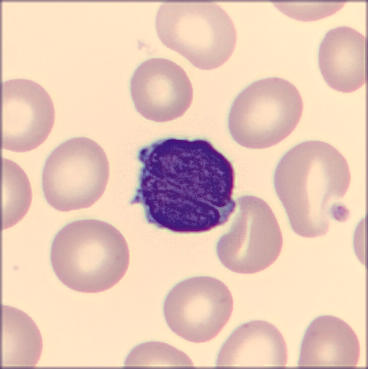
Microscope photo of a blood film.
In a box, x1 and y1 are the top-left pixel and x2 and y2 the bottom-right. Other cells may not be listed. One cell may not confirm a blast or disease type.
x1=133 y1=133 x2=235 y2=234: Sézary cell